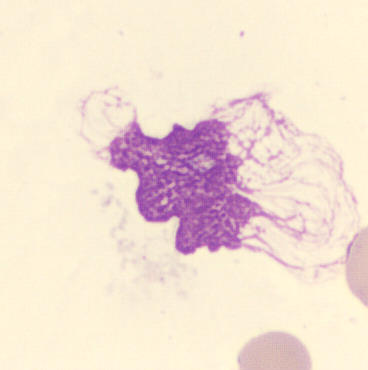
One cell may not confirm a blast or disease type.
Peripheral blood smear.
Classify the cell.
Lysed cell.